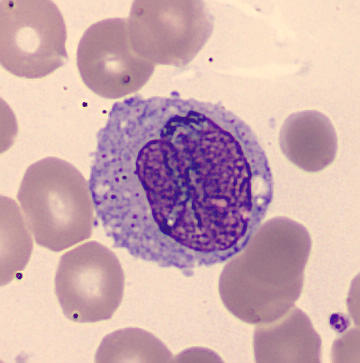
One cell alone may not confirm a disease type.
Blood smear, cell morphology.
Monoblast.